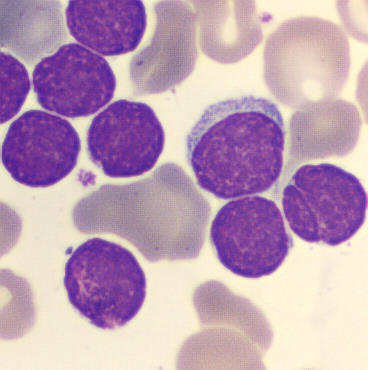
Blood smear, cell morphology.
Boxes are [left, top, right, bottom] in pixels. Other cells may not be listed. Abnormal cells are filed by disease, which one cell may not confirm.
7 cells are marked: follicular lymphoma cell (6) and lymphocyte (1).
Follicular lymphoma cell: [3, 121, 76, 191]
Follicular lymphoma cell: [23, 43, 115, 110]
Follicular lymphoma cell: [61, 235, 148, 331]
Follicular lymphoma cell: [86, 98, 165, 179]
Lymphocyte: [175, 92, 282, 200]
Follicular lymphoma cell: [179, 194, 288, 291]
Follicular lymphoma cell: [279, 162, 366, 246]